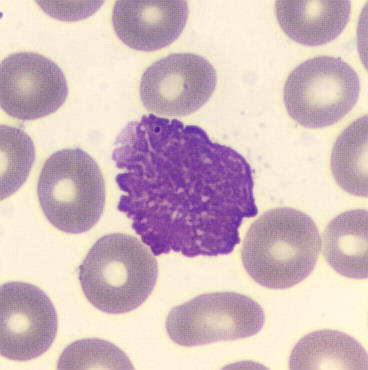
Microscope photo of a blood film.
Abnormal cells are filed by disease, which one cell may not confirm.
Classified as a lysed cell.